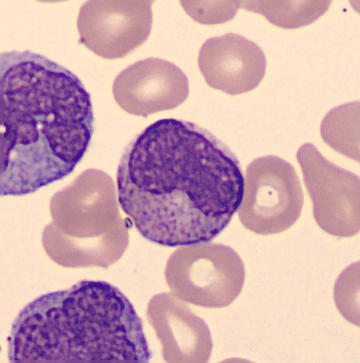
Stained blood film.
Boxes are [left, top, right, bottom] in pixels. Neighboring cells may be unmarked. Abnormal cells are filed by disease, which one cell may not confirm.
Metamyelocyte: [114, 117, 245, 248]